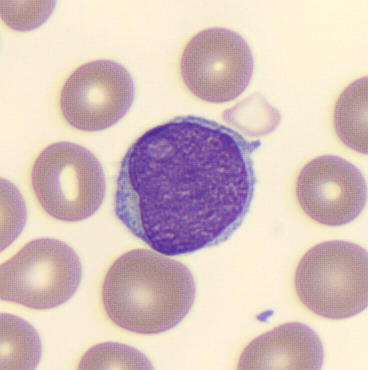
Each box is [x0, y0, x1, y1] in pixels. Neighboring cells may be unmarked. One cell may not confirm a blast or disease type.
Peripheral blood smear.
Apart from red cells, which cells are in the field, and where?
Mantle cell lymphoma cell: [111, 113, 259, 258]